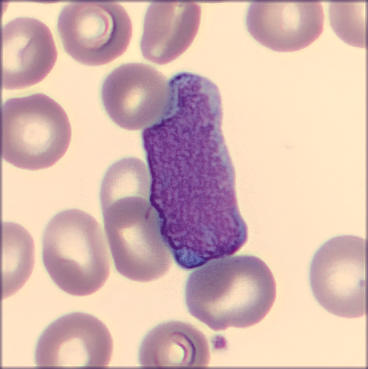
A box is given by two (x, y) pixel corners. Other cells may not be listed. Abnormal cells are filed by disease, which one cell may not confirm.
Stained blood film.
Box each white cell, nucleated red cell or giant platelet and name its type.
Undifferentiated blast: (140, 70)-(247, 271)